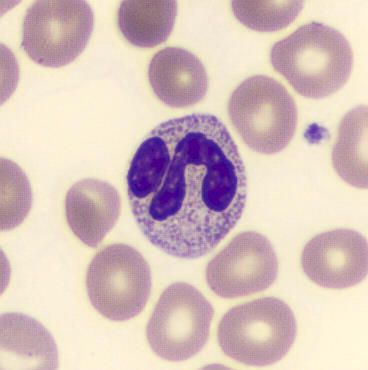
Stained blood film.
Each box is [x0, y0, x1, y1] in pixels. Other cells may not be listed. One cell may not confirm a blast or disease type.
[124, 110, 250, 260]: neutrophil